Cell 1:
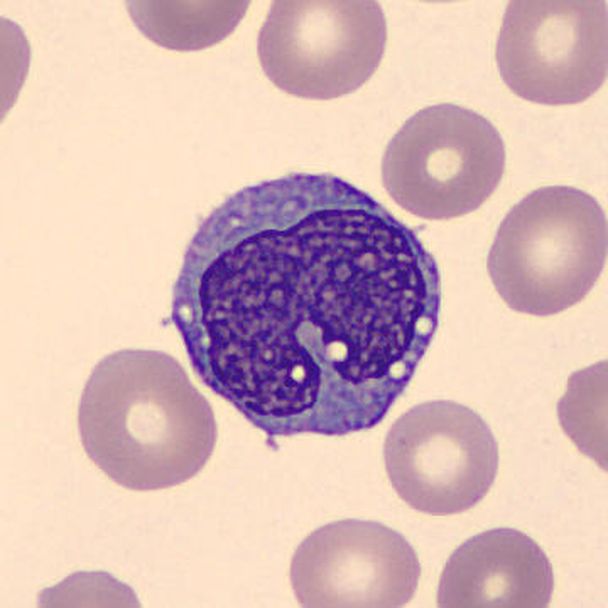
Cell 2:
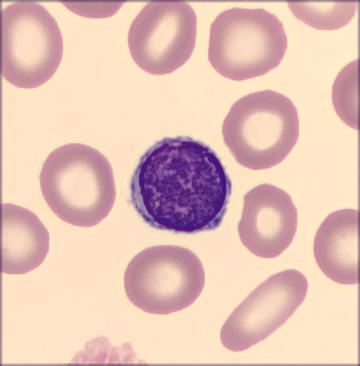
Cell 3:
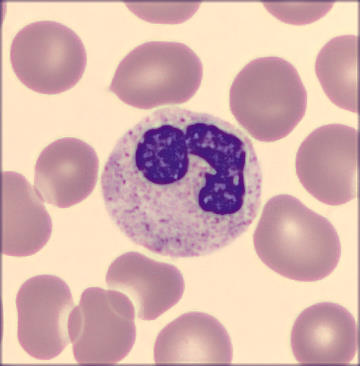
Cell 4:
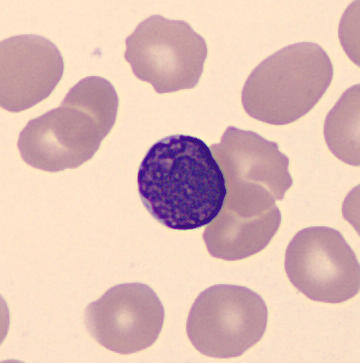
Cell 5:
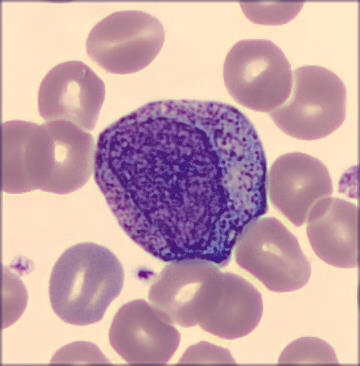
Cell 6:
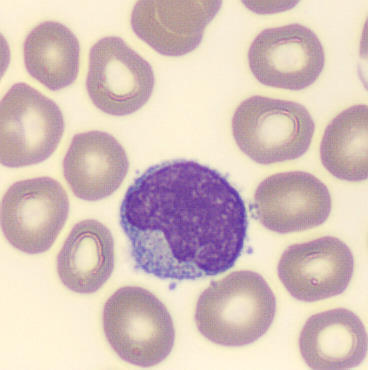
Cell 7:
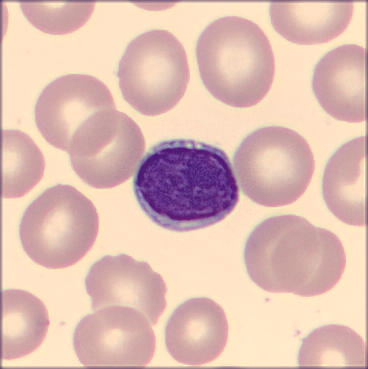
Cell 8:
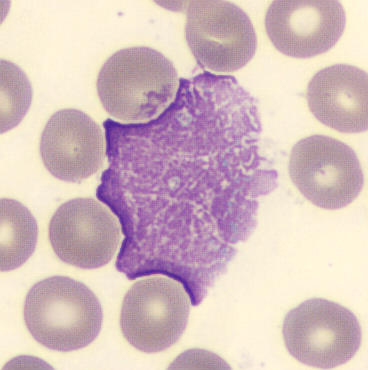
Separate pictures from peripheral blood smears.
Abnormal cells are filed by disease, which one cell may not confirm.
Cell 1: monocyte
Cell 2: chronic lymphocytic leukemia cell
Cell 3: neutrophil
Cell 4: follicular lymphoma cell
Cell 5: promyelocyte
Cell 6: large granular lymphocyte
Cell 7: lymphocyte
Cell 8: lysed cell